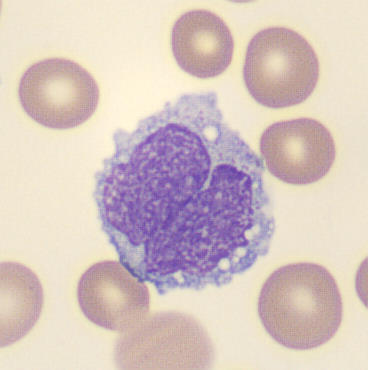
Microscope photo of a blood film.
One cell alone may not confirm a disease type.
This is a monocyte.